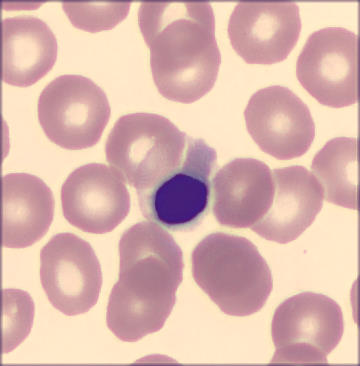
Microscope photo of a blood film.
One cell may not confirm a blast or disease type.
Classified as an erythroblast.